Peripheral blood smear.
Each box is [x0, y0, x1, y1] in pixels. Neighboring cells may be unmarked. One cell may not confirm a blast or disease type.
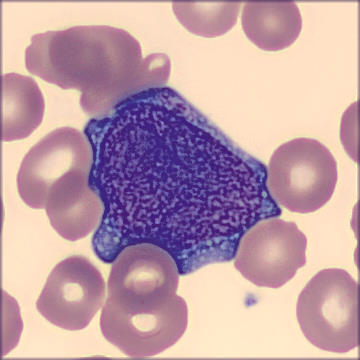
Lymphoblast: [81, 84, 274, 276]